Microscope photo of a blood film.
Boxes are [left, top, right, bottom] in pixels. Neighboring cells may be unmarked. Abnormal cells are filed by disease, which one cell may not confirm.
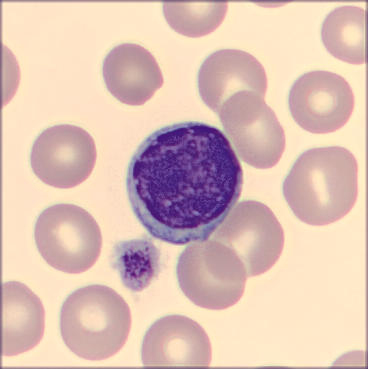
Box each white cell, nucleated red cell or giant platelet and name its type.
Chronic lymphocytic leukemia cell: [125, 119, 243, 245]